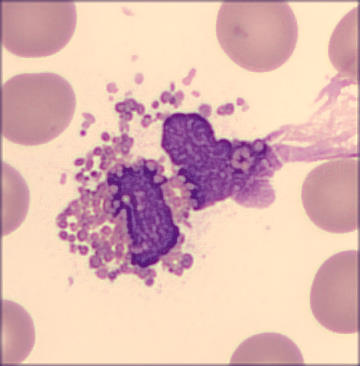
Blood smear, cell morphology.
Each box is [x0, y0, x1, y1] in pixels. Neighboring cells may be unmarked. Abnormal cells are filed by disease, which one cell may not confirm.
[55, 100, 279, 279]: lysed cell